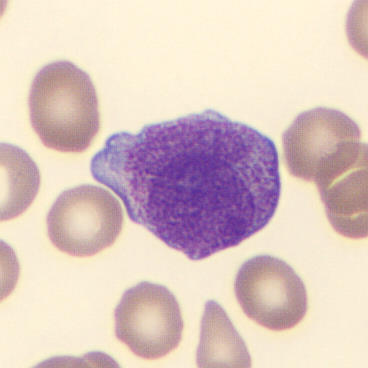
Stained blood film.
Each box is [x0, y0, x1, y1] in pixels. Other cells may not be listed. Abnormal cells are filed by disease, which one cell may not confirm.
[90, 102, 288, 264]: acute promyelocytic leukemia (AML-M3) cell